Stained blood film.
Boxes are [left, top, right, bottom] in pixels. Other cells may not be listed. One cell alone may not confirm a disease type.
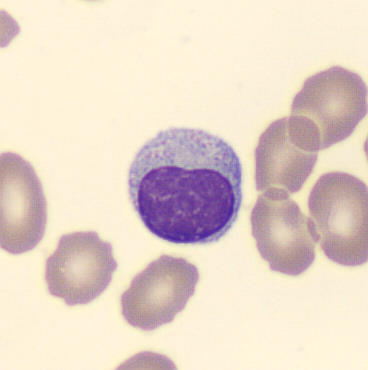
[126, 124, 246, 248]: large granular lymphocyte